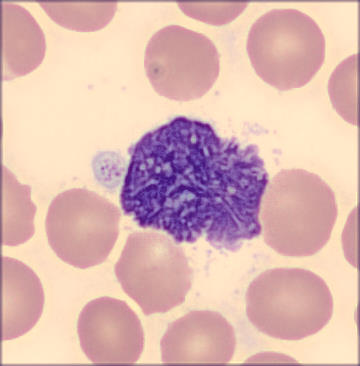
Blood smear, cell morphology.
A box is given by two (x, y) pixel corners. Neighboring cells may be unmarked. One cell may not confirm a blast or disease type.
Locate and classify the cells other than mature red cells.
Lysed cell: (118, 112)-(267, 253)